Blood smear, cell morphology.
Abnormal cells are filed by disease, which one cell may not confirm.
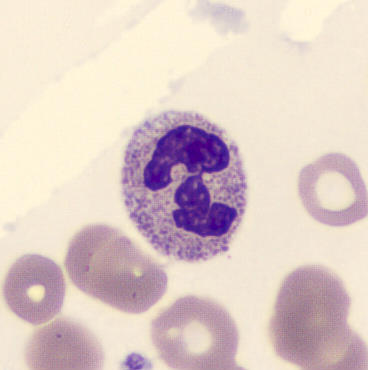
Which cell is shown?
Neutrophil.